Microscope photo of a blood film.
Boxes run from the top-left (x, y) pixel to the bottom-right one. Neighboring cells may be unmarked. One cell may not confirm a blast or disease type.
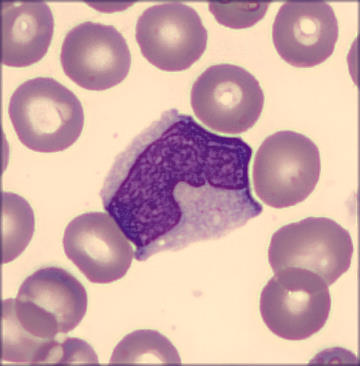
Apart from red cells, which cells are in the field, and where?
Hyperbasophilic/activated lymphocyte: (99, 109) to (263, 258)